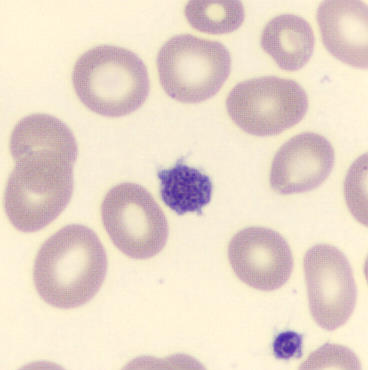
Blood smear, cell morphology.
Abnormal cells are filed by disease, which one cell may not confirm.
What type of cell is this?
The cell is a giant platelet.